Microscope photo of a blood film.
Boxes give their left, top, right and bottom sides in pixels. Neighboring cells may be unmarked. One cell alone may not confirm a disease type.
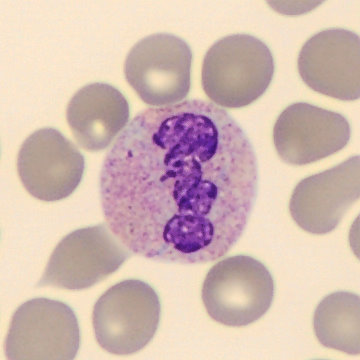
Neutrophil: left=96, top=97, right=261, bottom=267